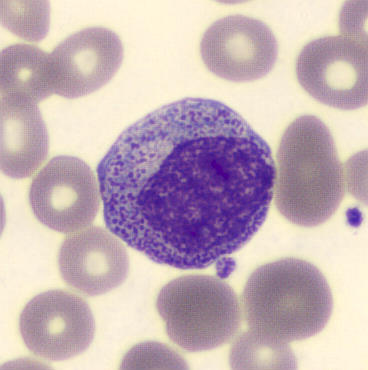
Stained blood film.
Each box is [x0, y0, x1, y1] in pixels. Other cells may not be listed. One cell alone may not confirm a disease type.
Promyelocyte: [95, 94, 278, 273]